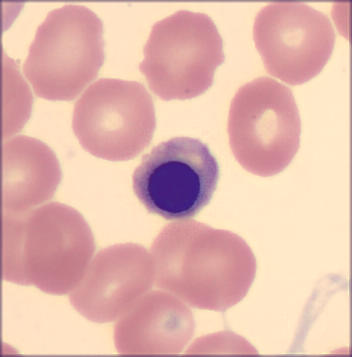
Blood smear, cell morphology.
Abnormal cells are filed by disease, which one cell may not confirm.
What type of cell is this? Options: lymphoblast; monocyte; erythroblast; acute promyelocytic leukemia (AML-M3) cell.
Erythroblast.